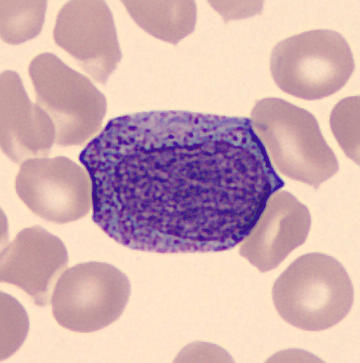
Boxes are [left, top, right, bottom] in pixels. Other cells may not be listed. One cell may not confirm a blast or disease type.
Peripheral blood smear.
[79, 102, 280, 255]: promyelocyte